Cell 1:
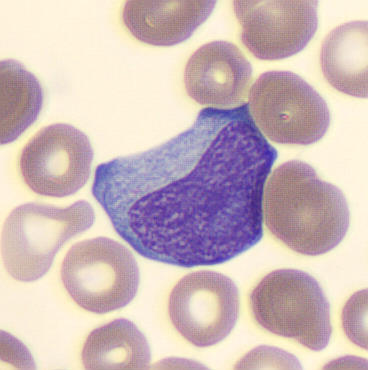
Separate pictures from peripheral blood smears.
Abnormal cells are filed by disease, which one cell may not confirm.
Hyperbasophilic/activated lymphocyte.
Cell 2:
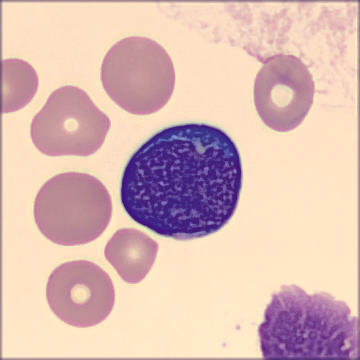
Lymphoblast.
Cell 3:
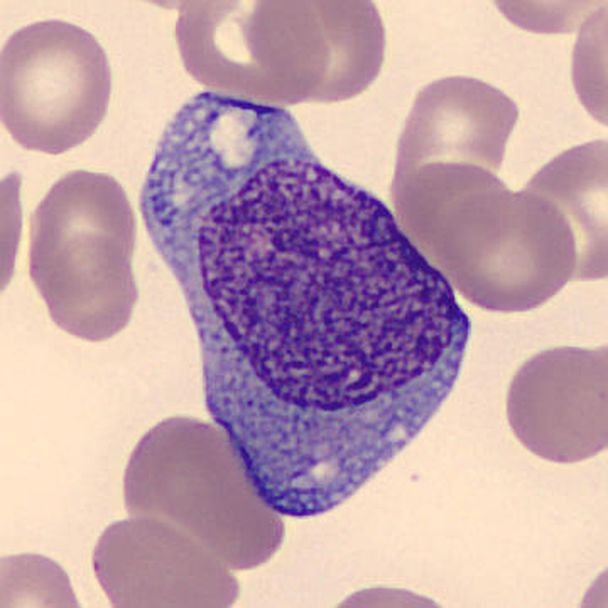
Myeloblast.
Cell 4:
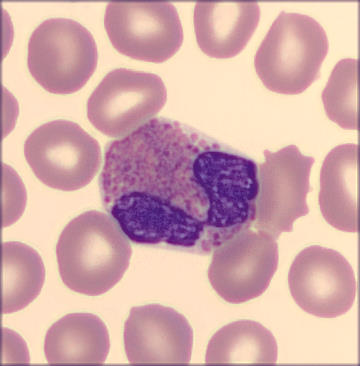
Eosinophil.